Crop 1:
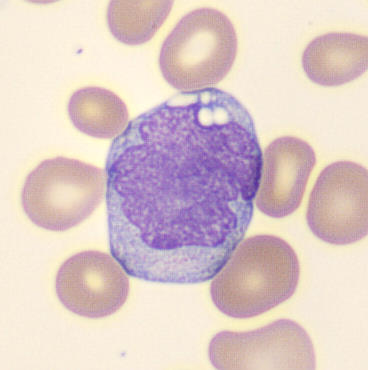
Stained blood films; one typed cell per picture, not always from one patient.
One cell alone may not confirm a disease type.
Monocyte.
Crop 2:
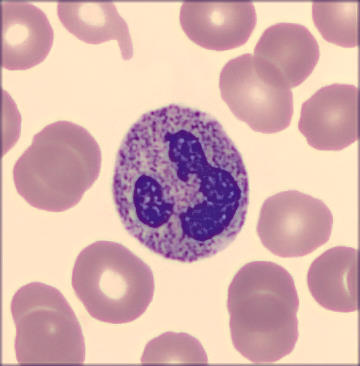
Neutrophil.
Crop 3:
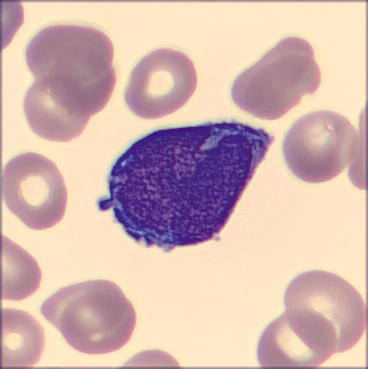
Acute promyelocytic leukemia (AML-M3) cell.
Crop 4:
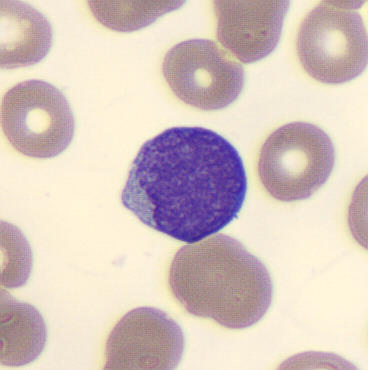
Undifferentiated blast.